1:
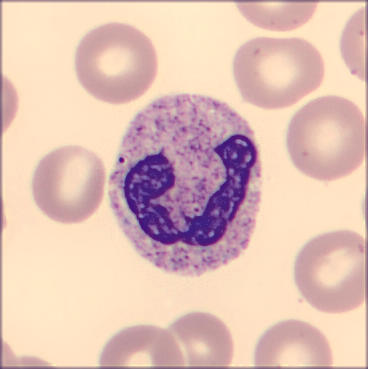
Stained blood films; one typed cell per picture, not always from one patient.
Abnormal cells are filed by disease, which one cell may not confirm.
Neutrophil.
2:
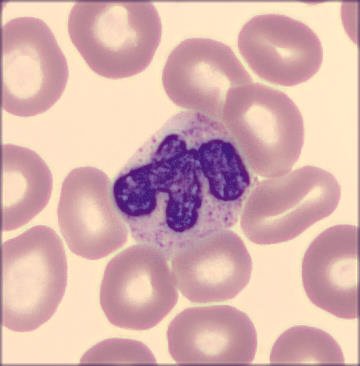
Neutrophil.
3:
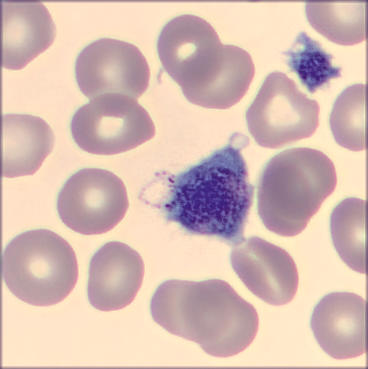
Giant platelet.
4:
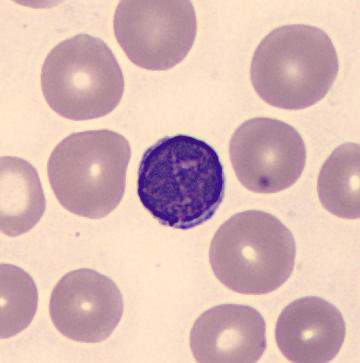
Chronic lymphocytic leukemia cell.